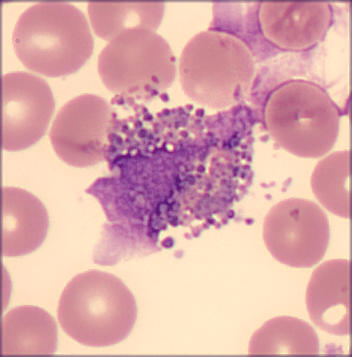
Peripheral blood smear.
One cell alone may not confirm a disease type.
Eosinophil.